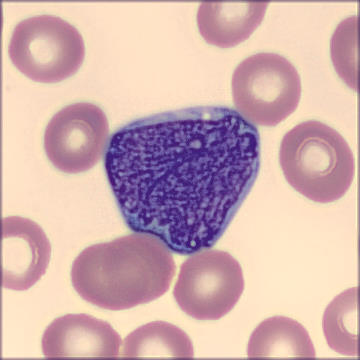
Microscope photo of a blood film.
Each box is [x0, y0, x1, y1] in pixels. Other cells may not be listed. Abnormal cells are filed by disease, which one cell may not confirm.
[103, 101, 263, 255]: undifferentiated blast